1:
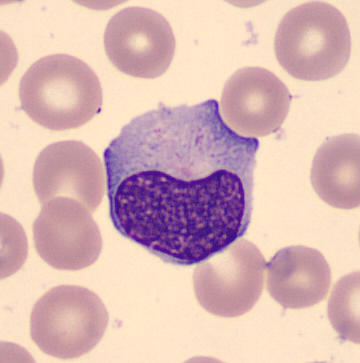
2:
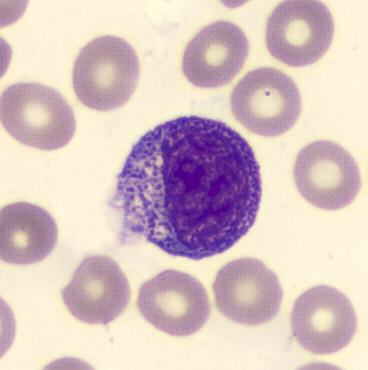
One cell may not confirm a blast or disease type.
Cells from blood smears; they may come from different patients.
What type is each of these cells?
1: hyperbasophilic/activated lymphocyte
2: promyelocyte